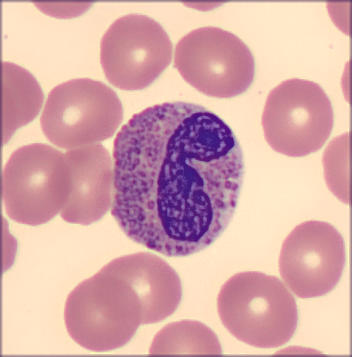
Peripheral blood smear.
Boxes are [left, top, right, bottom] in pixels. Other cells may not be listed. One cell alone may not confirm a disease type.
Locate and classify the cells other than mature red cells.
Eosinophil: [109, 100, 247, 258]